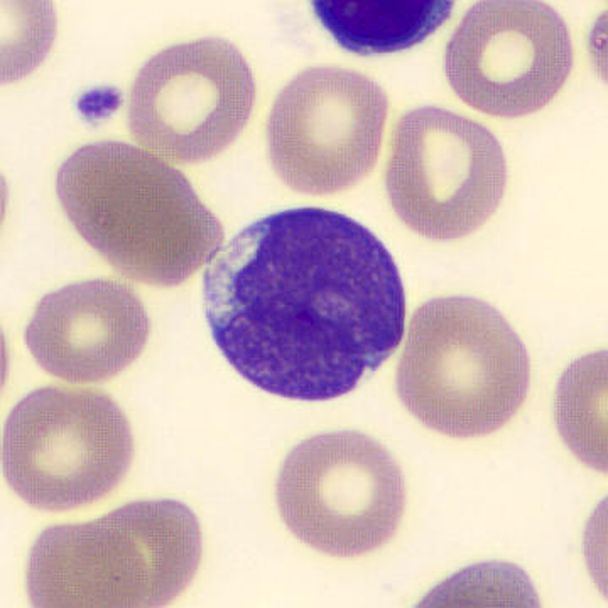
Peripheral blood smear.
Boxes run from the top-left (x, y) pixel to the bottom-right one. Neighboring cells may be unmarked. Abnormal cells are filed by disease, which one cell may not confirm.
(203, 202) to (410, 404): undifferentiated blast